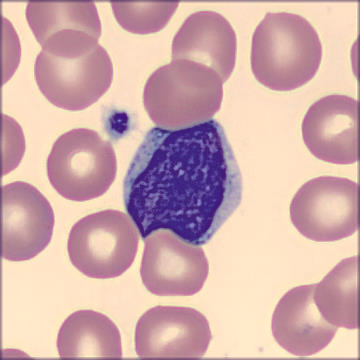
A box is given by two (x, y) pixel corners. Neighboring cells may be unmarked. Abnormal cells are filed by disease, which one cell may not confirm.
Stained blood film.
(121, 115)-(244, 247): chronic lymphocytic leukemia cell